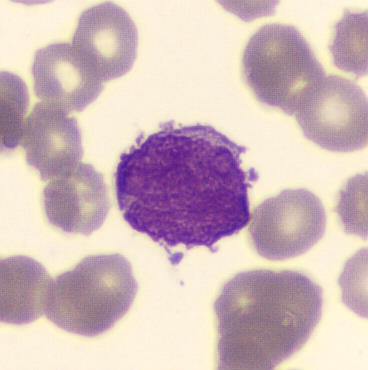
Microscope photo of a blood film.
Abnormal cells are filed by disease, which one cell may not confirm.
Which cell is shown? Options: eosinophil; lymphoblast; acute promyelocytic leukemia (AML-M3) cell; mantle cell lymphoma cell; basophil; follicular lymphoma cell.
Acute promyelocytic leukemia (AML-M3) cell.